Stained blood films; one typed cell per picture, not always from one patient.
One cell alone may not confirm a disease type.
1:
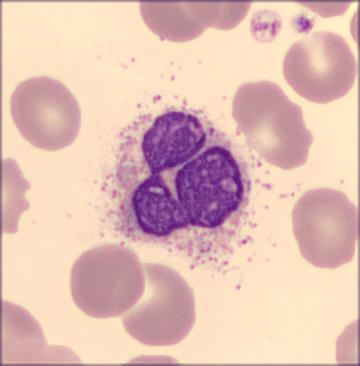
Lysed cell.
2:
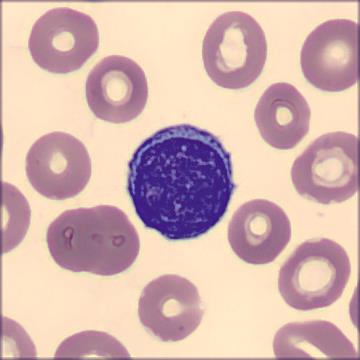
Lymphocyte.
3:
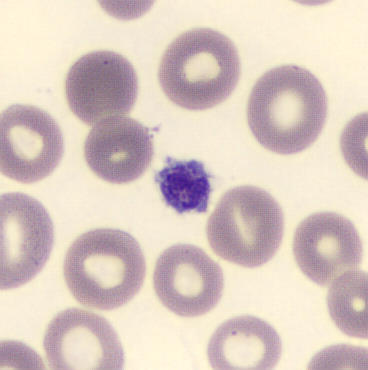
Giant platelet.
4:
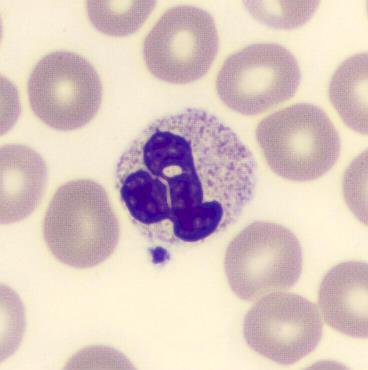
Neutrophil.